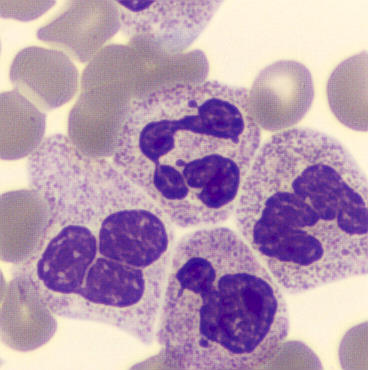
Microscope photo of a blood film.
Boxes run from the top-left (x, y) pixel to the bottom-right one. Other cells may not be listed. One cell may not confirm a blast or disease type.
Neutrophil: (103, 61) to (265, 223)